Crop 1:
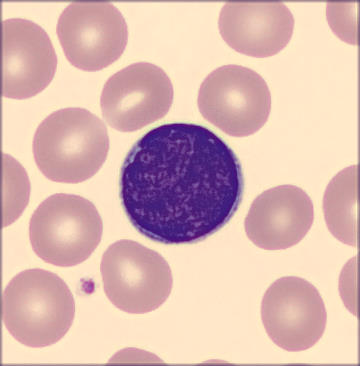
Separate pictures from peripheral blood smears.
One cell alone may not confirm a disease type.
Sézary cell.
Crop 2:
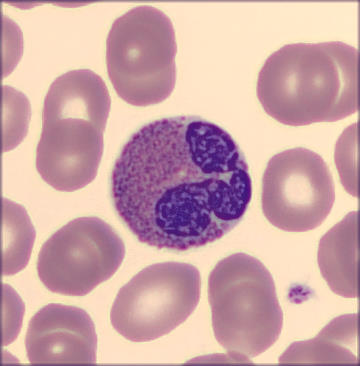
Eosinophil.
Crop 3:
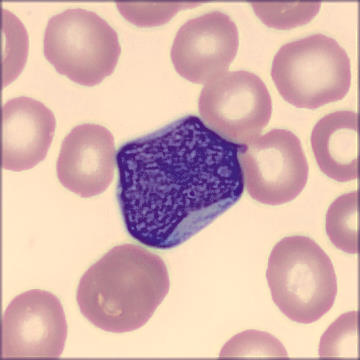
Undifferentiated blast.